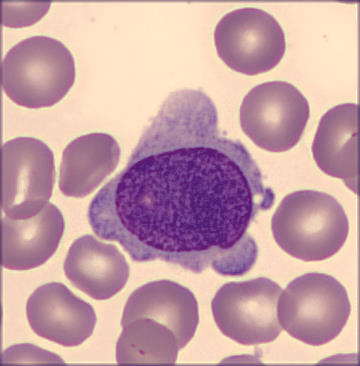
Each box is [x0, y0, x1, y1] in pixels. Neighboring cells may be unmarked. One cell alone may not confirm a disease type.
Microscope photo of a blood film.
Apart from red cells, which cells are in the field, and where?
Acute promyelocytic leukemia (AML-M3) cell: [91, 89, 262, 276]